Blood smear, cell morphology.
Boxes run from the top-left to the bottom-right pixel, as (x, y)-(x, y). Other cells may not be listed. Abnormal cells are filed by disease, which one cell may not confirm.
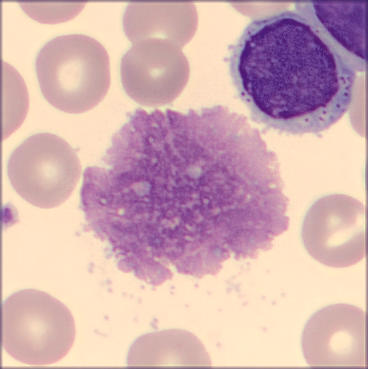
(78, 105)-(288, 281): lysed cell
(224, 12)-(355, 125): marginal zone lymphoma cell